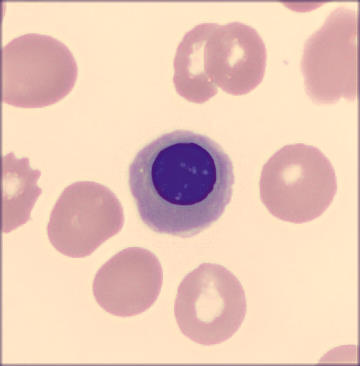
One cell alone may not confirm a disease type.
Microscope photo of a blood film.
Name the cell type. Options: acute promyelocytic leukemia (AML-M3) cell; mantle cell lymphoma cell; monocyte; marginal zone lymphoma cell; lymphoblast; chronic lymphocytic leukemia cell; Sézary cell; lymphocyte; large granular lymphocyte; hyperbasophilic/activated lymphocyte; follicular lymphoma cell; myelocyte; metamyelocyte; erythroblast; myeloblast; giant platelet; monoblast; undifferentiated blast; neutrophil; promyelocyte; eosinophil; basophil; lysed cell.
This is an erythroblast.